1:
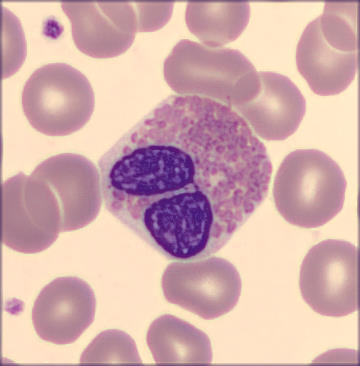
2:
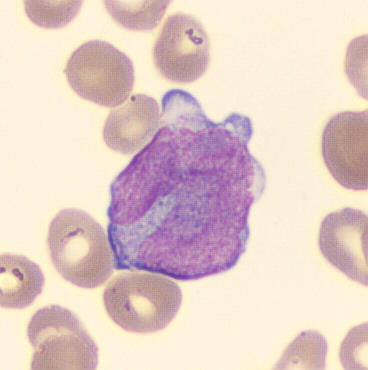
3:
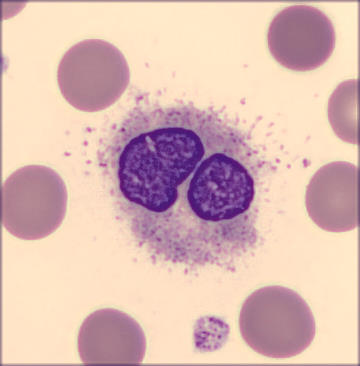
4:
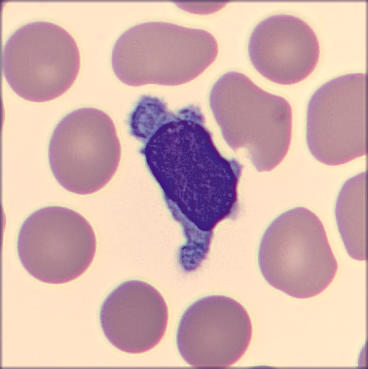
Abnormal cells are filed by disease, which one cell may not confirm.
Stained blood films; one typed cell per picture, not always from one patient.
1: eosinophil
2: acute promyelocytic leukemia (AML-M3) cell
3: lysed cell
4: lymphocyte